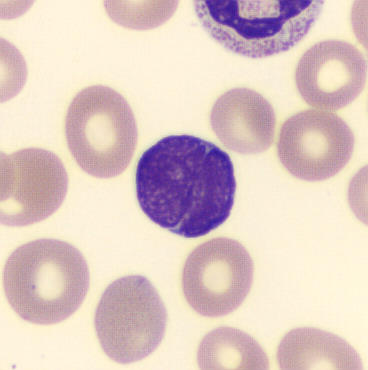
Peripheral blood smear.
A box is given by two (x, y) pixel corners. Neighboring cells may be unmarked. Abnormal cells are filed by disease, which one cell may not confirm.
Mantle cell lymphoma cell: (133, 132)-(238, 240)